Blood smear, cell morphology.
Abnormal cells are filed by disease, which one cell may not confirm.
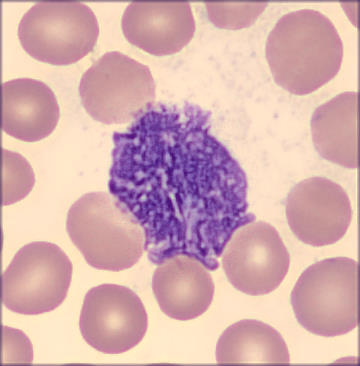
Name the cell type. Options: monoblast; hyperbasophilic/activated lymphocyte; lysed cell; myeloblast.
The cell is a lysed cell.